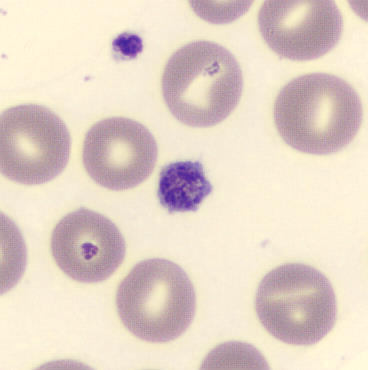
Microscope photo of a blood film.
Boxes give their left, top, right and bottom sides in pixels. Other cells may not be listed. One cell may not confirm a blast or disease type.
Giant platelet: left=137, top=147, right=212, bottom=214